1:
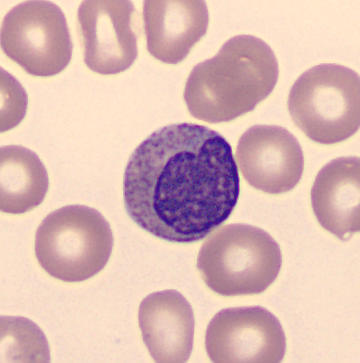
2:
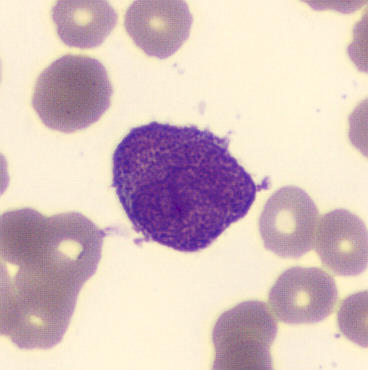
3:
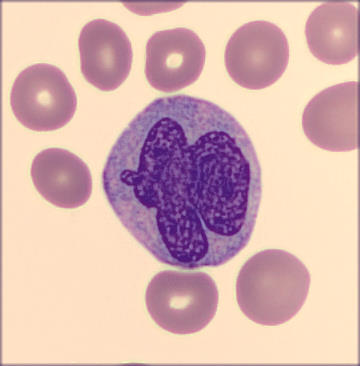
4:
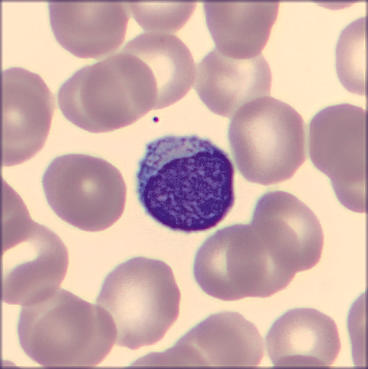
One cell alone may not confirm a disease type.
Stained blood films; one typed cell per picture, not always from one patient.
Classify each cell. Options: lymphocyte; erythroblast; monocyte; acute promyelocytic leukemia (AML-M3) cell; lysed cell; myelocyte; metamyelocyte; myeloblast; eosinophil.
1: metamyelocyte
2: acute promyelocytic leukemia (AML-M3) cell
3: monocyte
4: lymphocyte